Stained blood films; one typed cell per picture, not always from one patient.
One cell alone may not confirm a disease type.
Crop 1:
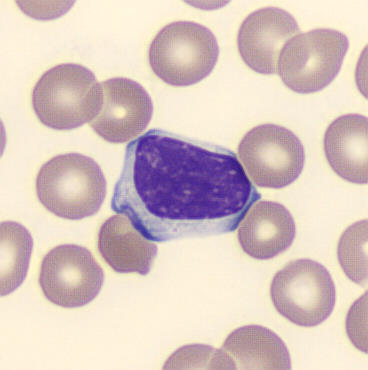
Lymphocyte.
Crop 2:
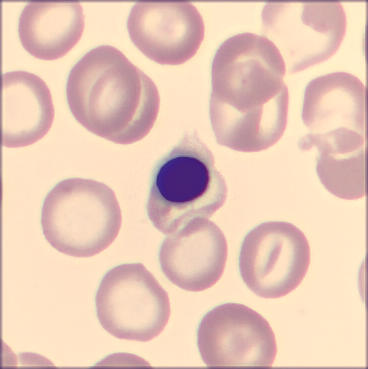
Erythroblast.